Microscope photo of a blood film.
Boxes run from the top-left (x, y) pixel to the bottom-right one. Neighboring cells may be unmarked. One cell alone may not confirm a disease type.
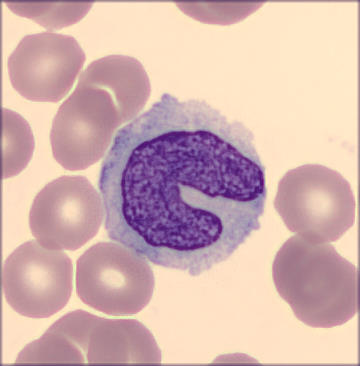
Monocyte: (96, 95) to (268, 275)